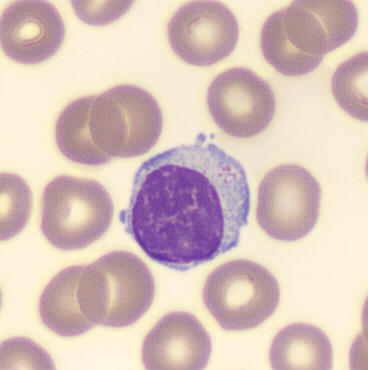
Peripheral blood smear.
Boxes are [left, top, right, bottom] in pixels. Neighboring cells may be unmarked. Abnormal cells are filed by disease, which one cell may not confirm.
Large granular lymphocyte: [124, 139, 253, 272]